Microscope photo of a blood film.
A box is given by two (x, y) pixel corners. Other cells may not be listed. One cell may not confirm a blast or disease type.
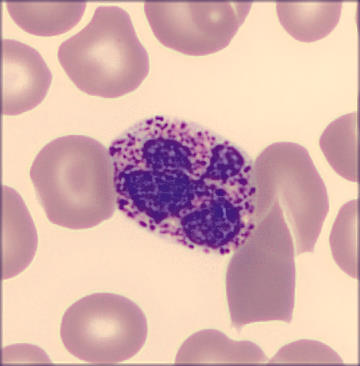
Basophil: (106, 114)-(256, 257)